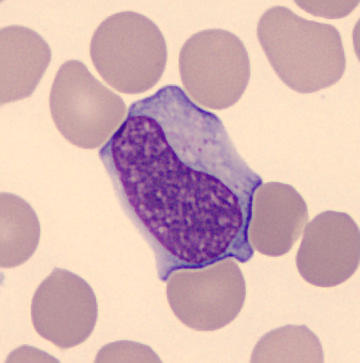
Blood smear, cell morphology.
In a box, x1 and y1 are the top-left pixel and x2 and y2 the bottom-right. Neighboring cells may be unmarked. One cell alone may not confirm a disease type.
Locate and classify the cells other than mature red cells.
Hyperbasophilic/activated lymphocyte: x1=97 y1=83 x2=259 y2=284